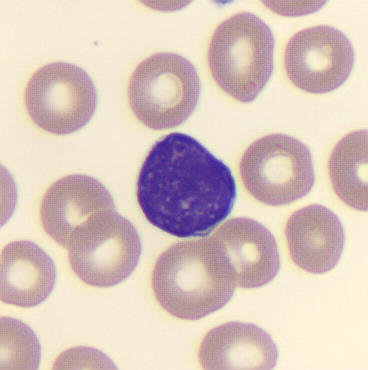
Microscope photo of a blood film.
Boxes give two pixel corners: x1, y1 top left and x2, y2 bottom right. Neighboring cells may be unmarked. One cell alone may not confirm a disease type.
x1=134 y1=129 x2=237 y2=239: lymphoblast